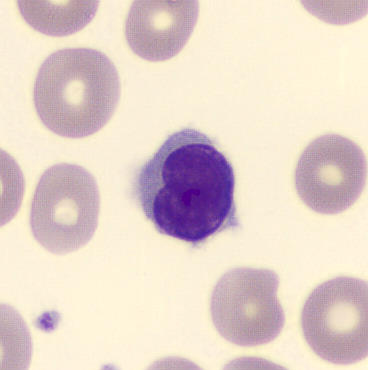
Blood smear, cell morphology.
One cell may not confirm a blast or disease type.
Cell type: Sézary cell.